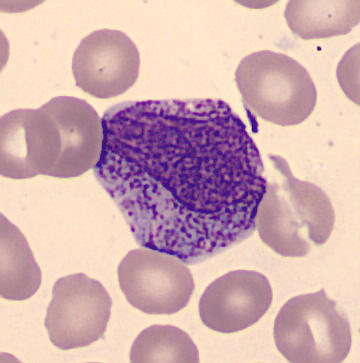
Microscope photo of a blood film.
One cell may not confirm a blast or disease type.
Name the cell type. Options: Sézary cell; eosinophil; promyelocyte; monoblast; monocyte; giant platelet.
The cell is a promyelocyte.